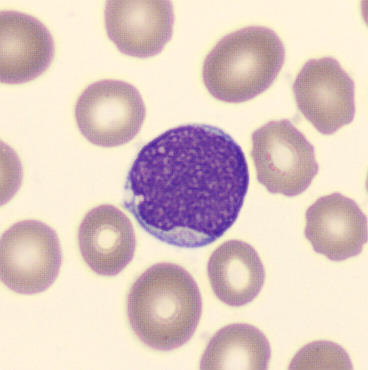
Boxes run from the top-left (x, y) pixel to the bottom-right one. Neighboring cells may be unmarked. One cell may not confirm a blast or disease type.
Peripheral blood smear.
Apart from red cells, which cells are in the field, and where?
Undifferentiated blast: (122, 104) to (252, 234)